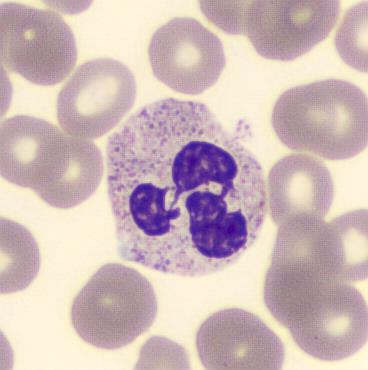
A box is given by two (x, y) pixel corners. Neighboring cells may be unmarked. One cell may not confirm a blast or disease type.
Stained blood film.
Neutrophil: (103, 96)-(268, 279)